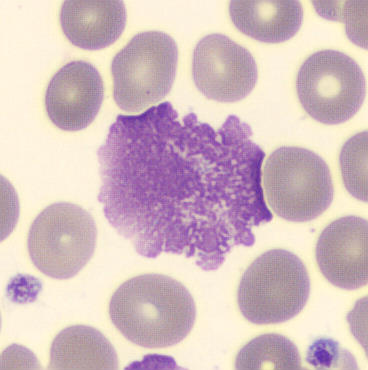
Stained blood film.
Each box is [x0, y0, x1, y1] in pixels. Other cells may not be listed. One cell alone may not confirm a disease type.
Lysed cell: [95, 99, 270, 271]